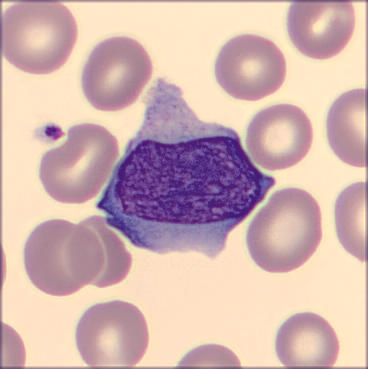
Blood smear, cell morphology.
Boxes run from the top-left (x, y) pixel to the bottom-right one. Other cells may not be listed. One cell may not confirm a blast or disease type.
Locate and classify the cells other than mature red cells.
Hyperbasophilic/activated lymphocyte: (96, 84) to (272, 257)